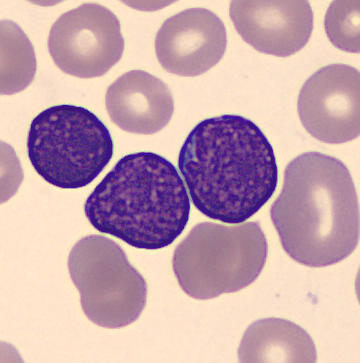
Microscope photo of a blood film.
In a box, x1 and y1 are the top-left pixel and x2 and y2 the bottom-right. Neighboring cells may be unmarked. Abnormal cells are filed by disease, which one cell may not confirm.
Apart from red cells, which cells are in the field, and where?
3 cells are marked: lymphoblast (3).
Lymphoblast: x1=25 y1=102 x2=112 y2=188
Lymphoblast: x1=84 y1=150 x2=189 y2=249
Lymphoblast: x1=177 y1=112 x2=276 y2=222